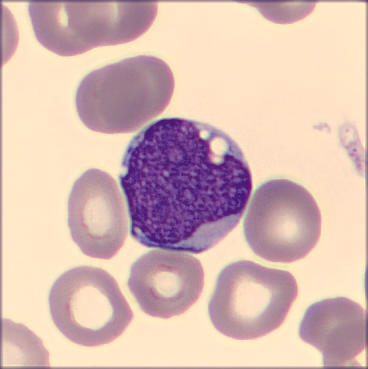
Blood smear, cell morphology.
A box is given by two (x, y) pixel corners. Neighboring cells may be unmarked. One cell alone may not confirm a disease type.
Myeloblast: (117, 115)-(254, 256)